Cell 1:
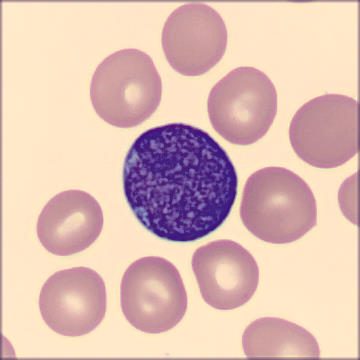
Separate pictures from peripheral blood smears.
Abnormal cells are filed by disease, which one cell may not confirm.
Undifferentiated blast.
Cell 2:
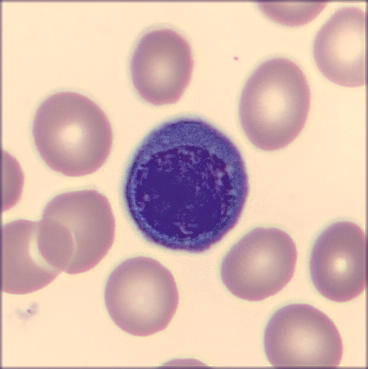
Erythroblast.